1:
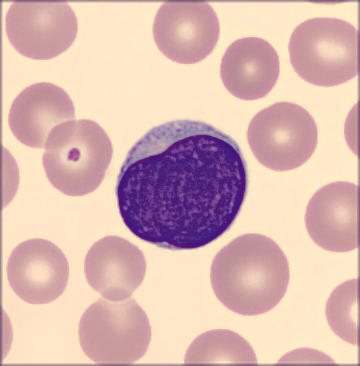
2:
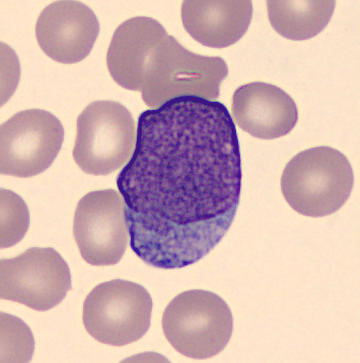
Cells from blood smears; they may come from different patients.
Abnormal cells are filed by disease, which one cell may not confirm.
1: Sézary cell
2: myeloblast